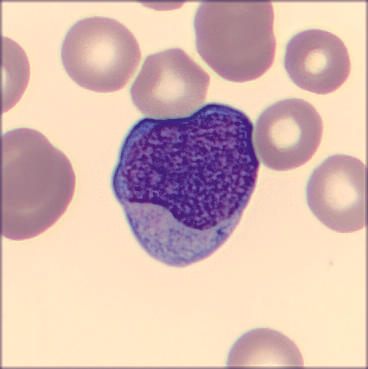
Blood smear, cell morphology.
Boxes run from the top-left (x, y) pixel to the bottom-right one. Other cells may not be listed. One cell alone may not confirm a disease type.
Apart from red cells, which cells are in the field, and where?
Myeloblast: (110, 102) to (261, 268)